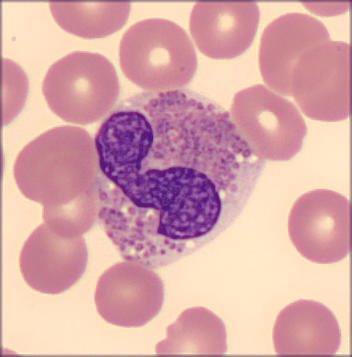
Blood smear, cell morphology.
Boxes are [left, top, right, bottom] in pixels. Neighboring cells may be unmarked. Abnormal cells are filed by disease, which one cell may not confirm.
Eosinophil: [91, 83, 265, 269]